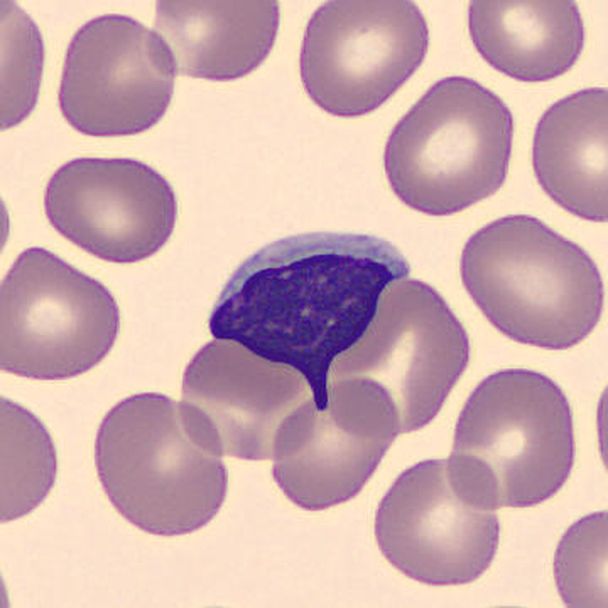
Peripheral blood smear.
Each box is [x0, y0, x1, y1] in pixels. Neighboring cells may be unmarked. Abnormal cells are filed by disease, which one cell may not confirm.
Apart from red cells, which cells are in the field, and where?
Chronic lymphocytic leukemia cell: [202, 228, 413, 382]